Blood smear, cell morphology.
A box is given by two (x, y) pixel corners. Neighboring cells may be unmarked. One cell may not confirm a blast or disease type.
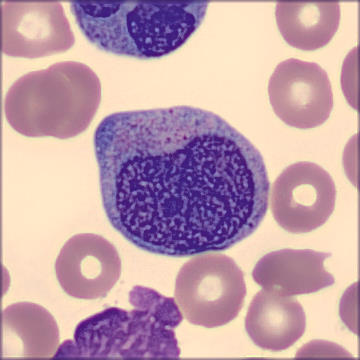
(92, 103)-(271, 259): acute promyelocytic leukemia (AML-M3) cell